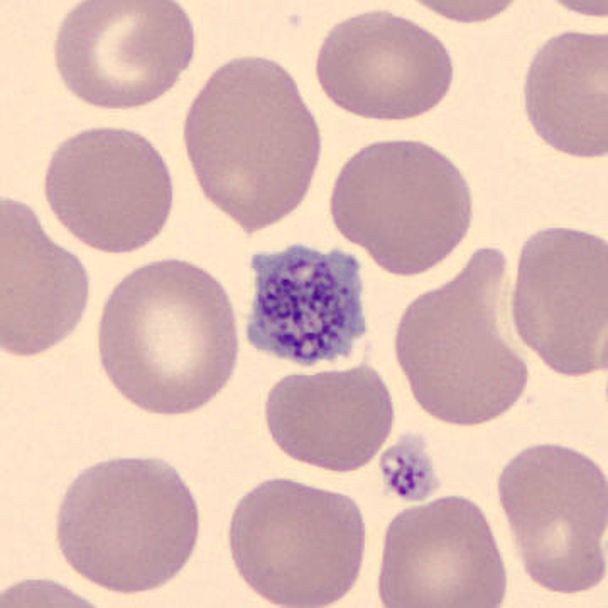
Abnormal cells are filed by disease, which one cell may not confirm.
Microscope photo of a blood film.
The cell is a giant platelet.